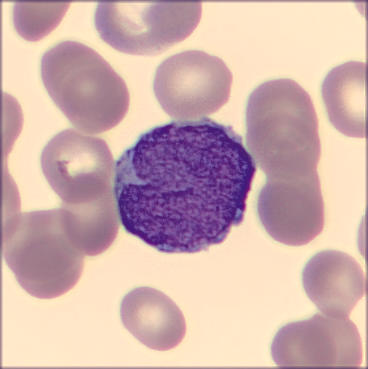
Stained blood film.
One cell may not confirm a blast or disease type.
Cell type: acute promyelocytic leukemia (AML-M3) cell.